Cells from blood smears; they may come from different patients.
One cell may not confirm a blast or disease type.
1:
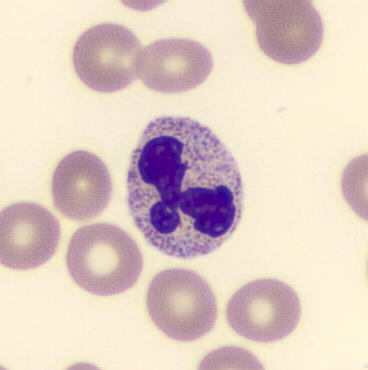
Neutrophil.
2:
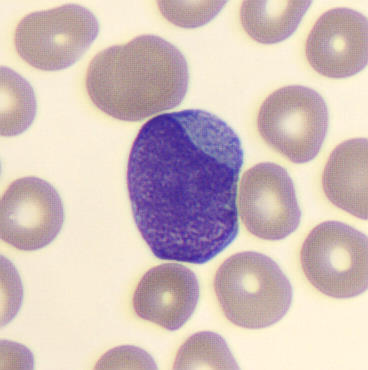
Myeloblast.